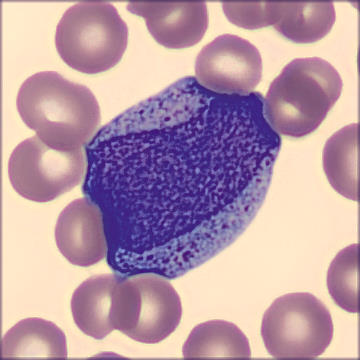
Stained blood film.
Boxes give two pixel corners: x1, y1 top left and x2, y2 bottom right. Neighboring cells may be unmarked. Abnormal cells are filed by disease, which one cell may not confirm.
x1=82 y1=73 x2=279 y2=281: acute promyelocytic leukemia (AML-M3) cell